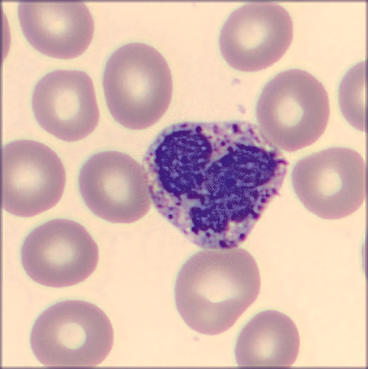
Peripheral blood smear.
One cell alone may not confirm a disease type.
The cell is a basophil.